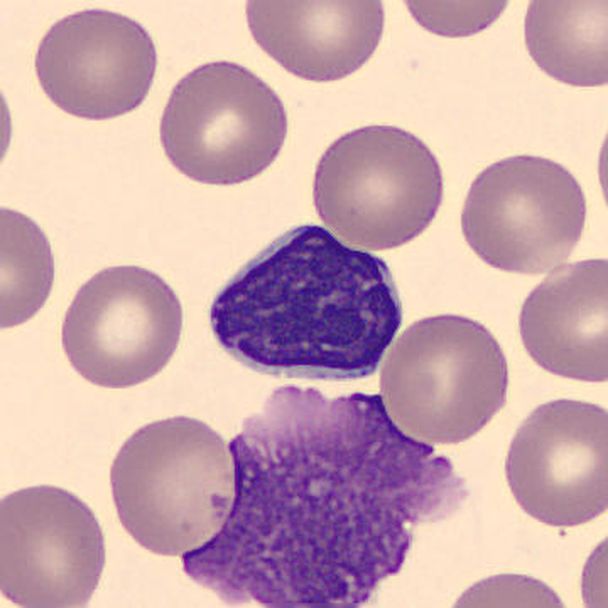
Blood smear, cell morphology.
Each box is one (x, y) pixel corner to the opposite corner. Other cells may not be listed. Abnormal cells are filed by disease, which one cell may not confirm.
(176, 396) to (440, 600): lysed cell
(208, 221) to (405, 385): chronic lymphocytic leukemia cell